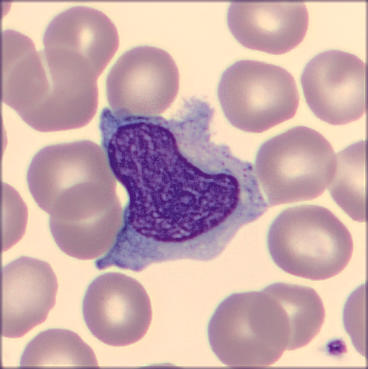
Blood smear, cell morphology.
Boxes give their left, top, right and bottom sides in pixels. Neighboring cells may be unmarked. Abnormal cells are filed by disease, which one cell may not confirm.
Hyperbasophilic/activated lymphocyte: left=96, top=97, right=265, bottom=268